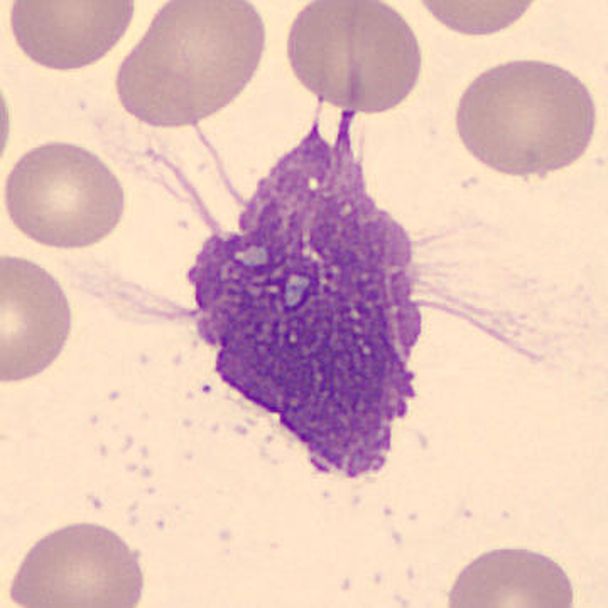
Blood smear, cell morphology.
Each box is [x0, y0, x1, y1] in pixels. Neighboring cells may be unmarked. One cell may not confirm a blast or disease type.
[189, 133, 425, 481]: lysed cell